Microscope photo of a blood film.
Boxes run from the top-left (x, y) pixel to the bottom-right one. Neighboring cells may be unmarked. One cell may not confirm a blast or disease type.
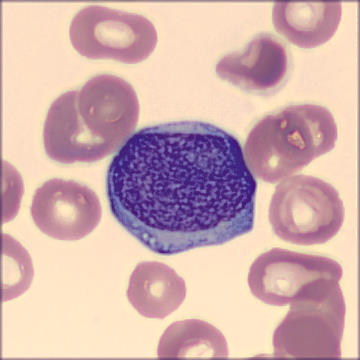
(103, 116) to (258, 255): undifferentiated blast